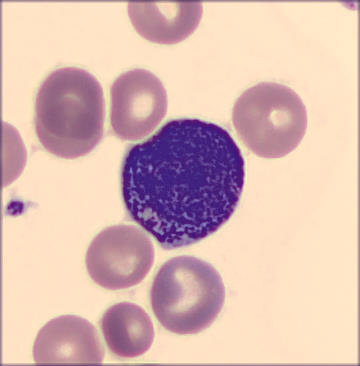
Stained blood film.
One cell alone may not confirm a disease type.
Myelocyte.